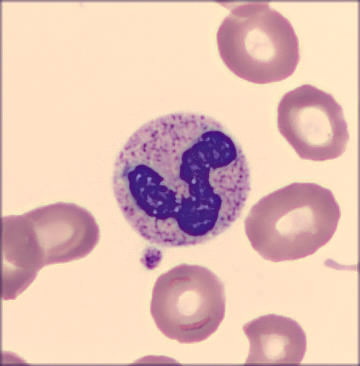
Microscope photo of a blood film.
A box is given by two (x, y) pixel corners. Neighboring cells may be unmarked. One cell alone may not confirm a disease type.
Neutrophil: (111, 108)-(250, 249)